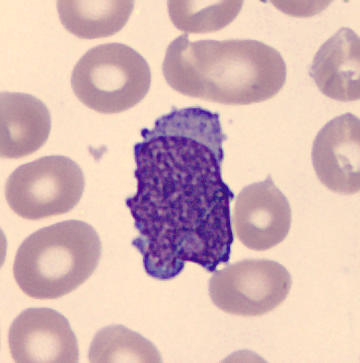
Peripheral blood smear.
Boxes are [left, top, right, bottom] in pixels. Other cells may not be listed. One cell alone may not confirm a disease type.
Lymphoblast: [124, 105, 236, 278]